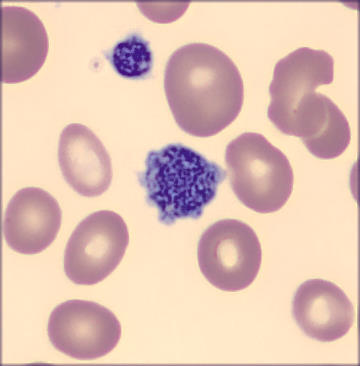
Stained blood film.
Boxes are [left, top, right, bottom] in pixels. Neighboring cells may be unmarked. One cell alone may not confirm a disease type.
Giant platelet: [137, 142, 223, 224]